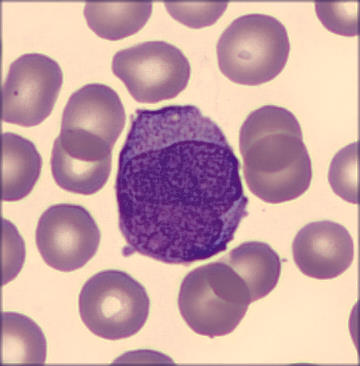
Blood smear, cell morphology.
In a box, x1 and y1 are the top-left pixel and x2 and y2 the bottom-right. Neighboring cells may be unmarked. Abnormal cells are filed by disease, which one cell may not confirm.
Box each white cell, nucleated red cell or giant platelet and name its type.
Acute promyelocytic leukemia (AML-M3) cell: x1=110 y1=104 x2=249 y2=265